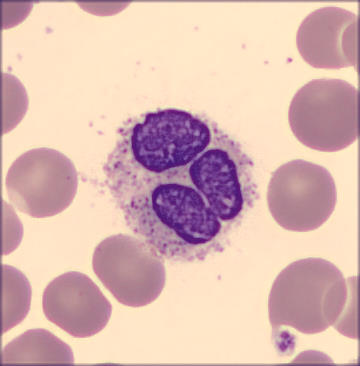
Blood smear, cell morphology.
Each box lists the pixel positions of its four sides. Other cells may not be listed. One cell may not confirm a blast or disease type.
left=100, top=106, right=255, bottom=264: lysed cell